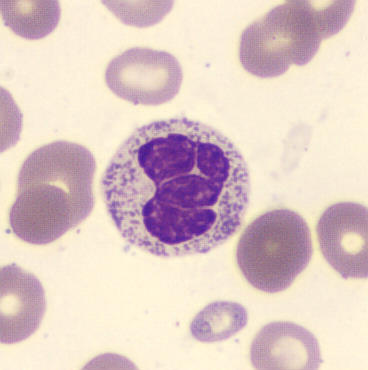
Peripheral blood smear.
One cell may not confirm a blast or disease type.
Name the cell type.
This is a neutrophil.